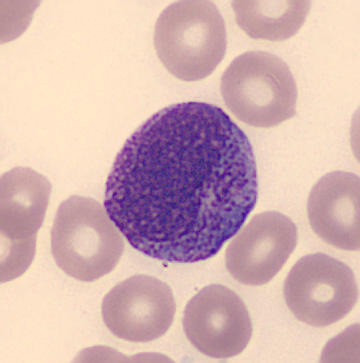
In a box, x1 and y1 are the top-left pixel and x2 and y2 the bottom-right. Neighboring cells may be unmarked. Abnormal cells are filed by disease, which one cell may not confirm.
Microscope photo of a blood film.
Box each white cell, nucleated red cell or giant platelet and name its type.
Promyelocyte: x1=102 y1=100 x2=259 y2=264